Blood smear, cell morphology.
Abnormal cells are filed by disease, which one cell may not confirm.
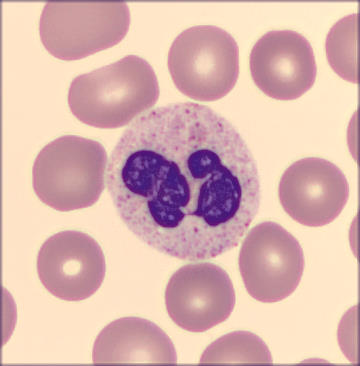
Neutrophil.